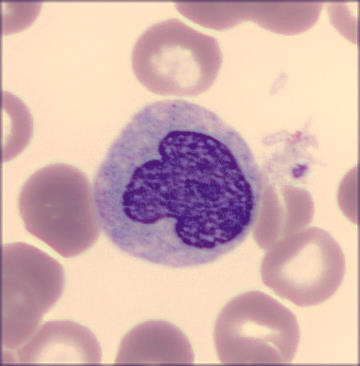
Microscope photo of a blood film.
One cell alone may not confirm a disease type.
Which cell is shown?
This is a monocyte.